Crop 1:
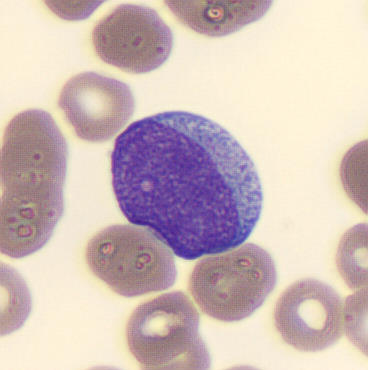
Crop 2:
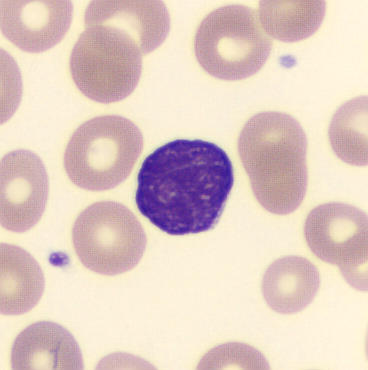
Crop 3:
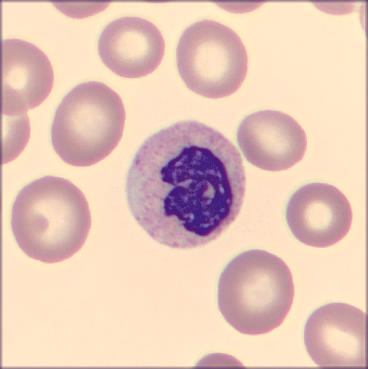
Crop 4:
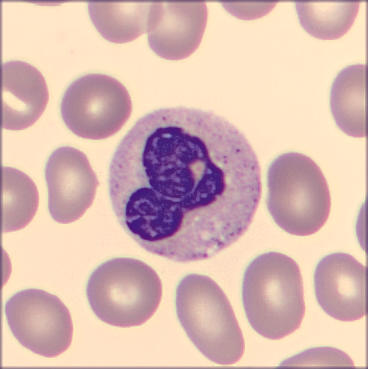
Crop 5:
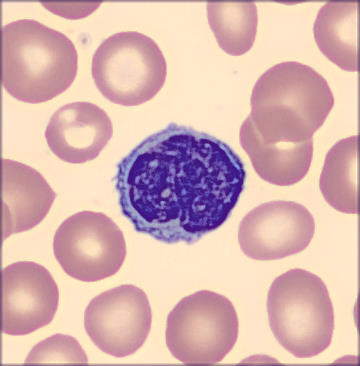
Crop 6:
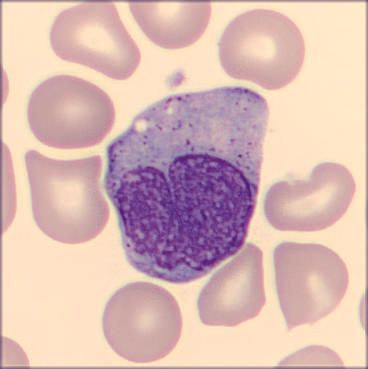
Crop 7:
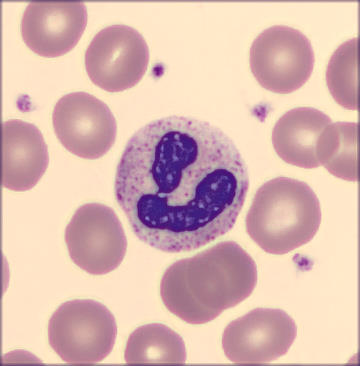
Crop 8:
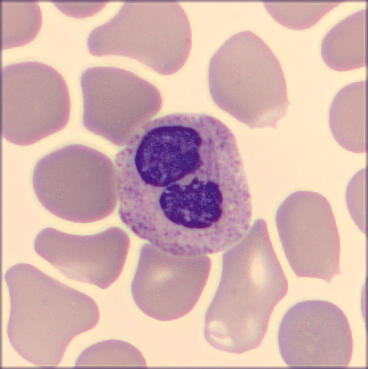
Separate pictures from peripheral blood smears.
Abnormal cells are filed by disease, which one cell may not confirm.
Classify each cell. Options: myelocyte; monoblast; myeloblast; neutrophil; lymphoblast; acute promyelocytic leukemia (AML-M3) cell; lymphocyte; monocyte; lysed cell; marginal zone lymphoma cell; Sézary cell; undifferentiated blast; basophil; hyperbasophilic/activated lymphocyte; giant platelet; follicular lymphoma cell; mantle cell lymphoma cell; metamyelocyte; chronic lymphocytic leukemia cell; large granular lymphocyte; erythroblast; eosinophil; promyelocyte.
Crop 1: undifferentiated blast
Crop 2: lymphocyte
Crop 3: neutrophil
Crop 4: neutrophil
Crop 5: follicular lymphoma cell
Crop 6: monocyte
Crop 7: neutrophil
Crop 8: neutrophil